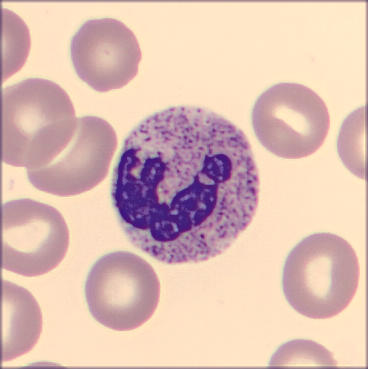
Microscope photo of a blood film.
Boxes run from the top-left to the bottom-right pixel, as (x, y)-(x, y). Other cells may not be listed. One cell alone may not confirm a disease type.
Neutrophil: (109, 104)-(261, 266)